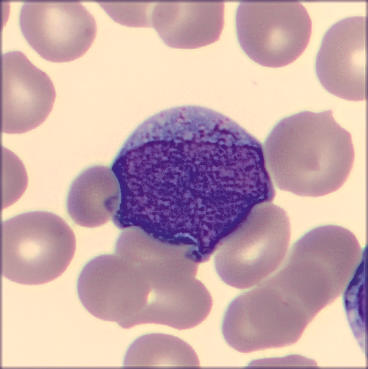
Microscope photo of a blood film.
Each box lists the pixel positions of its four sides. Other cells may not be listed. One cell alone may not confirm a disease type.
Myeloblast: left=108, top=104, right=272, bottom=261